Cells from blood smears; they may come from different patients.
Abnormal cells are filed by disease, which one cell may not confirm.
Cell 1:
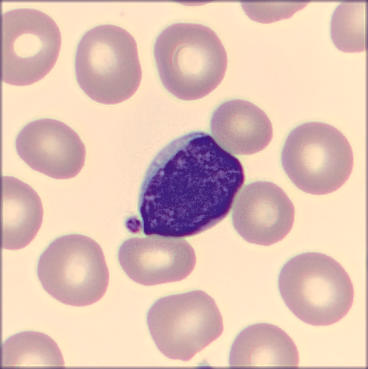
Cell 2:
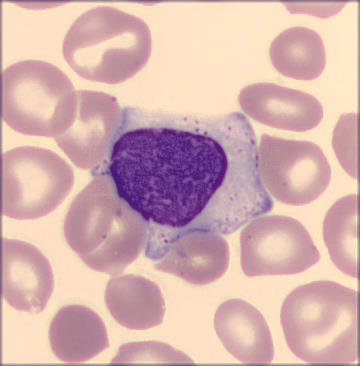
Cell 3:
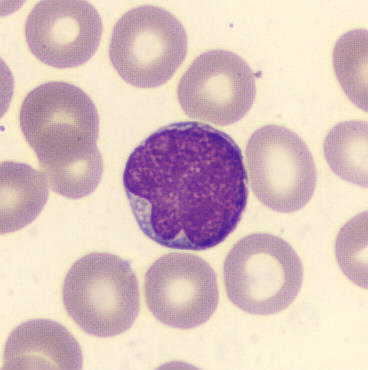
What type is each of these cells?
Cell 1: chronic lymphocytic leukemia cell
Cell 2: large granular lymphocyte
Cell 3: mantle cell lymphoma cell